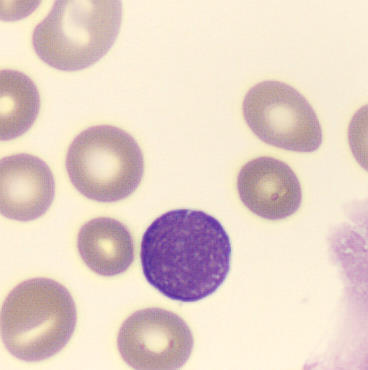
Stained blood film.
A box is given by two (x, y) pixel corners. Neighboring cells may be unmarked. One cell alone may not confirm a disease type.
Follicular lymphoma cell: (138, 203)-(235, 304)